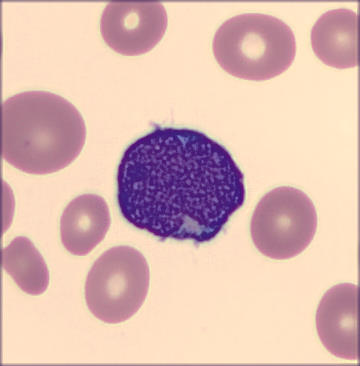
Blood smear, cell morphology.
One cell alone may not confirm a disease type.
Classified as a lymphoblast.